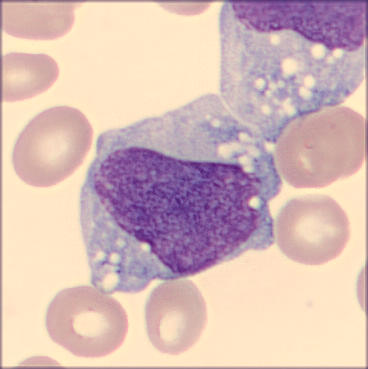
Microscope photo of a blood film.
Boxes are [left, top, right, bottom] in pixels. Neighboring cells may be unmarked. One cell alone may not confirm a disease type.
Monoblast: [78, 92, 278, 294]